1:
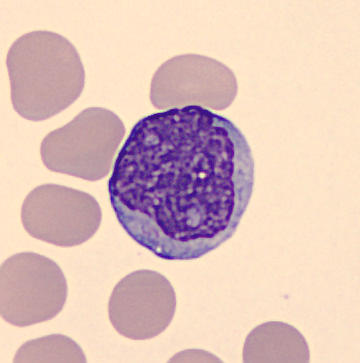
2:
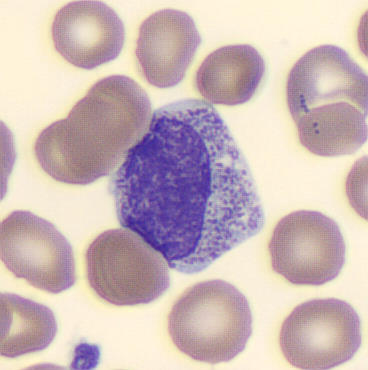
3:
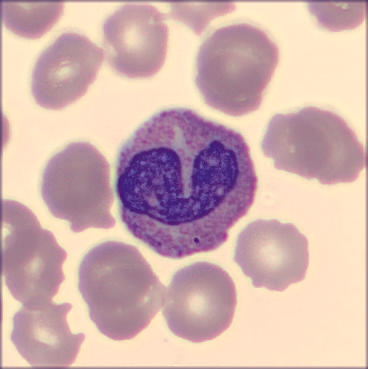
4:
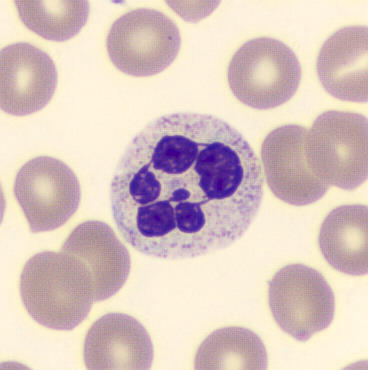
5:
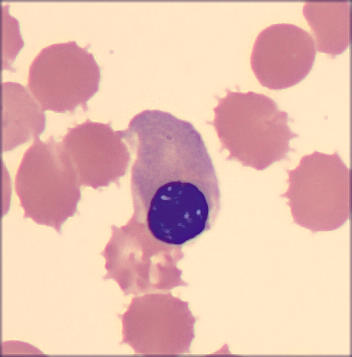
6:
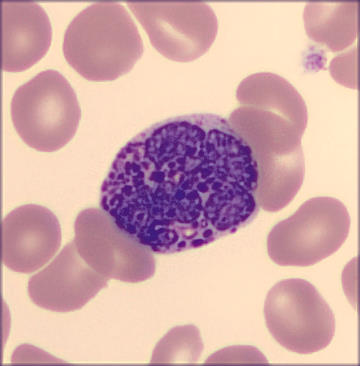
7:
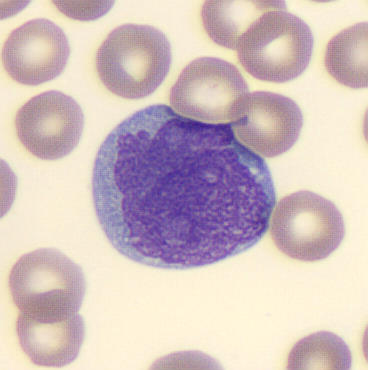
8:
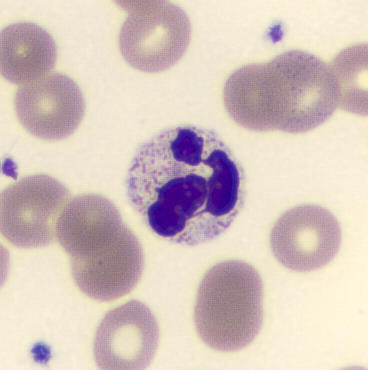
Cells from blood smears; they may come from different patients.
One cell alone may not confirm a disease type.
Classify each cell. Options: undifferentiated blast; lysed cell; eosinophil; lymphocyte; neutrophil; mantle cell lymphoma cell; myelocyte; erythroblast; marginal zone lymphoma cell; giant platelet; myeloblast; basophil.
1: mantle cell lymphoma cell
2: myelocyte
3: eosinophil
4: neutrophil
5: erythroblast
6: basophil
7: myeloblast
8: neutrophil